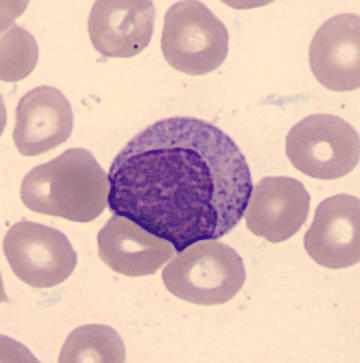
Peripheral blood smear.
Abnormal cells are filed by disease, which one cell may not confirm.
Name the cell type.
Myelocyte.